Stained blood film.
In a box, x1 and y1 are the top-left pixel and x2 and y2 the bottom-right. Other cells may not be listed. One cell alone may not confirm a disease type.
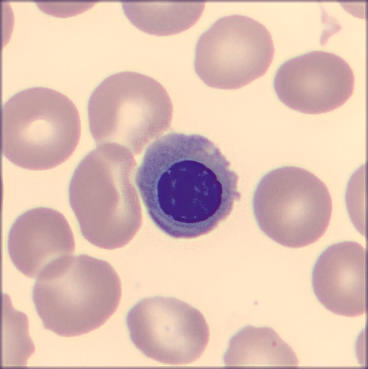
Erythroblast: x1=135 y1=132 x2=237 y2=239